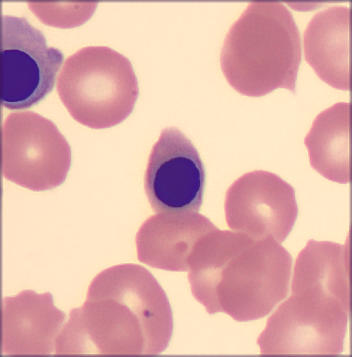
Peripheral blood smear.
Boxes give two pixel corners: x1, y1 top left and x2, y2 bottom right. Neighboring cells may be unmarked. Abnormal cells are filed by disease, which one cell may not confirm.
x1=0 y1=15 x2=59 y2=109: erythroblast
x1=143 y1=129 x2=206 y2=215: erythroblast